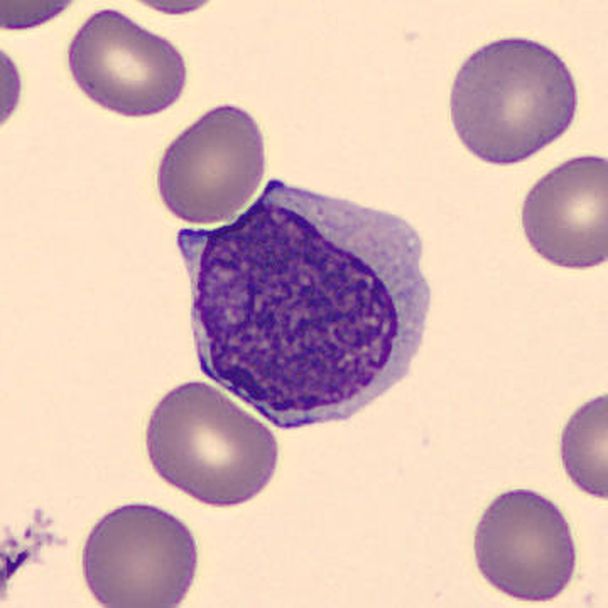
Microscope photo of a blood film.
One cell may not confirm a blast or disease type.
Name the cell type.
The cell is a marginal zone lymphoma cell.